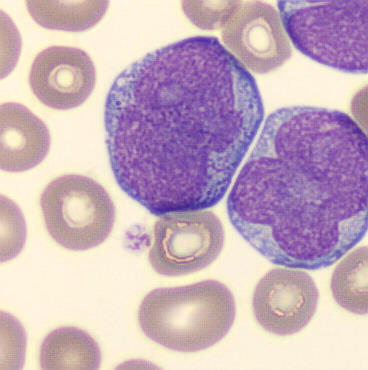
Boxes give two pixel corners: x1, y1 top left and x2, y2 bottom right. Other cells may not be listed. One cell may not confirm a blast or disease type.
Microscope photo of a blood film.
Monoblast: x1=98 y1=31 x2=268 y2=216
Monoblast: x1=236 y1=109 x2=364 y2=261